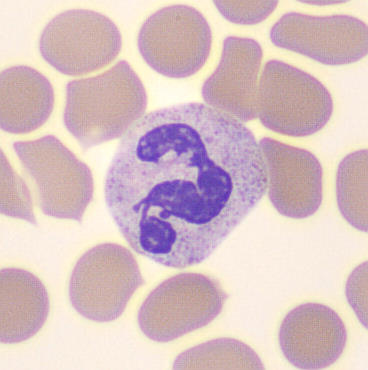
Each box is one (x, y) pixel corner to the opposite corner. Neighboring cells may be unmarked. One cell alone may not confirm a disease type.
Microscope photo of a blood film.
(101, 100) to (270, 272): neutrophil